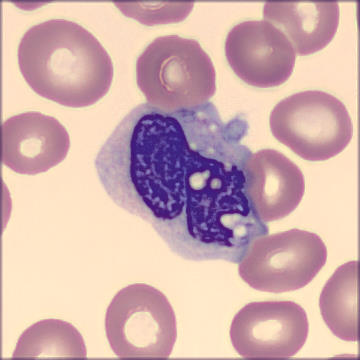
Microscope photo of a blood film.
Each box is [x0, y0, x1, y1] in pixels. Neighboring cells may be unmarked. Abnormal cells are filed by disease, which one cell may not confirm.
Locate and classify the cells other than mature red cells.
Monocyte: [94, 94, 271, 265]